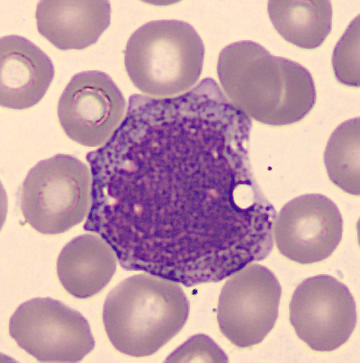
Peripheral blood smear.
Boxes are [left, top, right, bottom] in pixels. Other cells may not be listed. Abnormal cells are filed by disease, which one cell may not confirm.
[82, 78, 270, 290]: promyelocyte